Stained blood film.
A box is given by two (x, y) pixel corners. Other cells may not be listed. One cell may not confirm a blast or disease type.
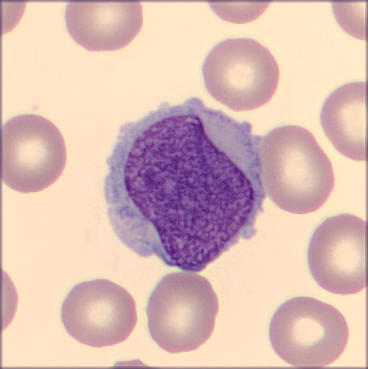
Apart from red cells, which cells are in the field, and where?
Monoblast: (102, 98)-(266, 272)